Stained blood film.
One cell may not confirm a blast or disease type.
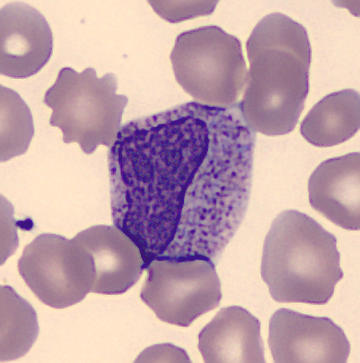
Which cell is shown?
Myelocyte.